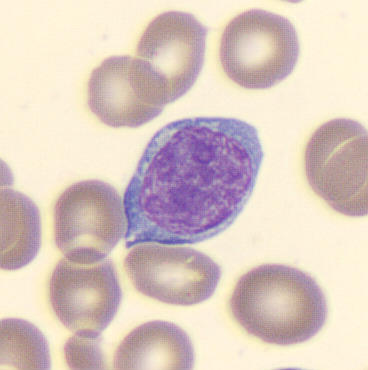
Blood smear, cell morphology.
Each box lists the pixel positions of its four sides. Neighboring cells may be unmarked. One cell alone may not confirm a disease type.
Chronic lymphocytic leukemia cell: left=118, top=112, right=267, bottom=252